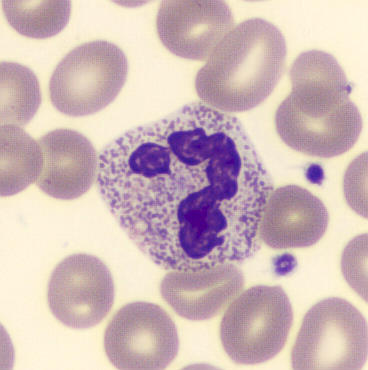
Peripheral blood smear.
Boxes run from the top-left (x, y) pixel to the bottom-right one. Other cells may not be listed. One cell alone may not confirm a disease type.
Neutrophil: (93, 100) to (273, 280)